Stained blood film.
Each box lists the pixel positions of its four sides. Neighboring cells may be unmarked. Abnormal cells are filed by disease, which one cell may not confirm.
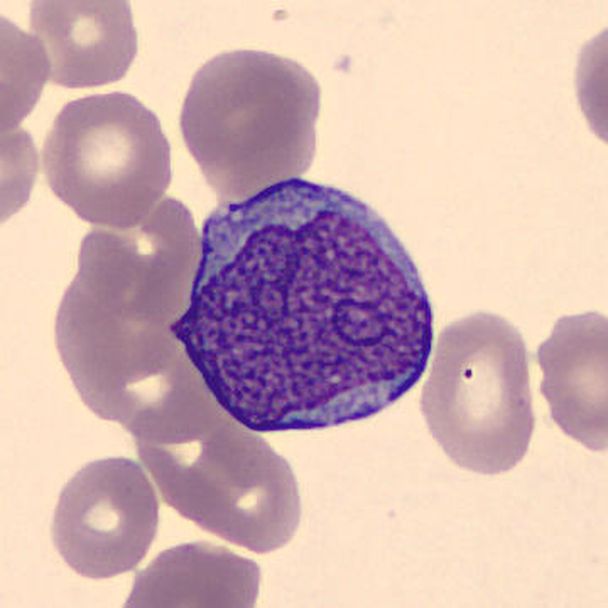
left=175, top=173, right=438, bottom=430: myeloblast